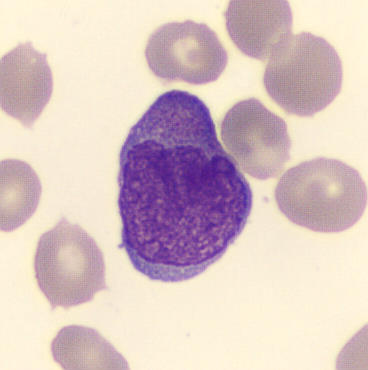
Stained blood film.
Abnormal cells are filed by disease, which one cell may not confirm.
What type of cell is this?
Acute promyelocytic leukemia (AML-M3) cell.